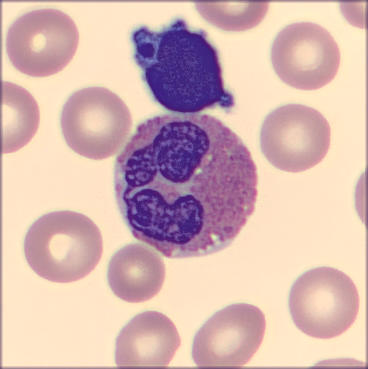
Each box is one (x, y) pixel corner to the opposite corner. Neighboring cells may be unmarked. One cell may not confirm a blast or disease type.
Stained blood film.
Eosinophil: (112, 113) to (259, 261)
Lymphocyte: (120, 12) to (251, 101)